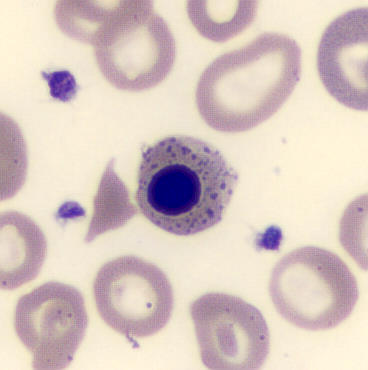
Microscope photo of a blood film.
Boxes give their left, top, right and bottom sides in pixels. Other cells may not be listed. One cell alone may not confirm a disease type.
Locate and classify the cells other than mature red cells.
Erythroblast: left=134, top=133, right=238, bottom=238